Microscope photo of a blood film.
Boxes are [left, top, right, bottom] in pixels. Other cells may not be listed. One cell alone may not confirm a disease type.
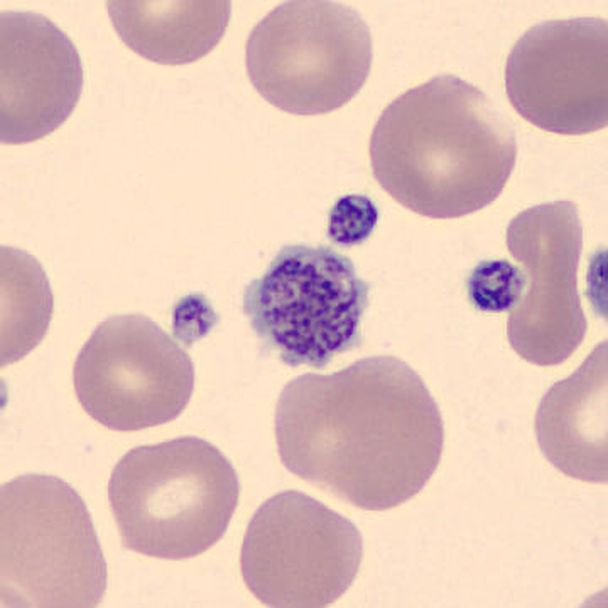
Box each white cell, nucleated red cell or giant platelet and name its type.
Giant platelet: [242, 246, 372, 368]